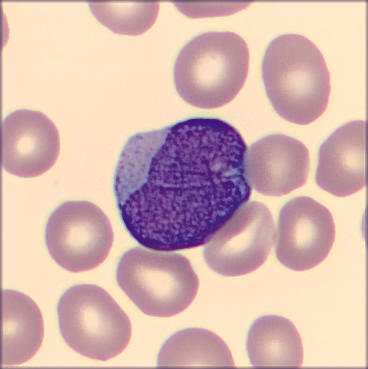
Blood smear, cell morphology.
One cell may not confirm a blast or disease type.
Cell type: myeloblast.